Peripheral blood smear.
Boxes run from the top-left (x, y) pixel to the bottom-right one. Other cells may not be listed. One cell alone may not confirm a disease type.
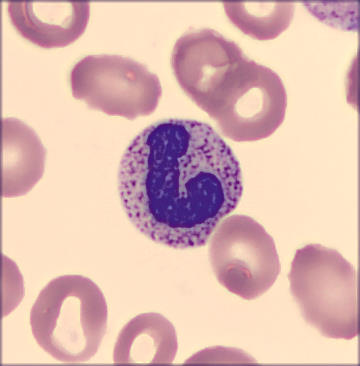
(115, 118) to (243, 249): neutrophil